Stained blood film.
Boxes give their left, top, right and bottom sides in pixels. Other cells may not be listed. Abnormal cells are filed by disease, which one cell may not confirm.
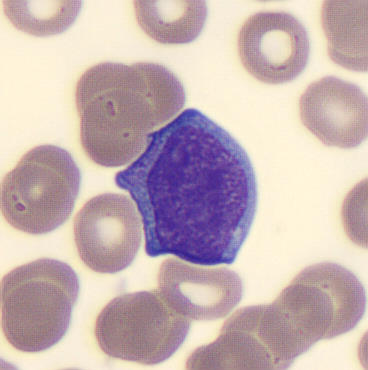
left=117, top=105, right=262, bottom=271: myeloblast